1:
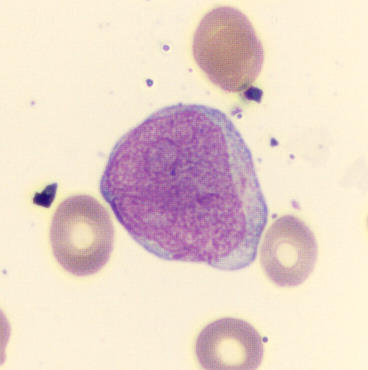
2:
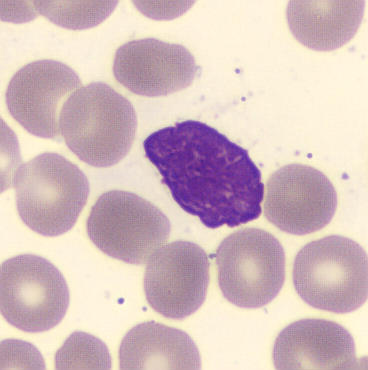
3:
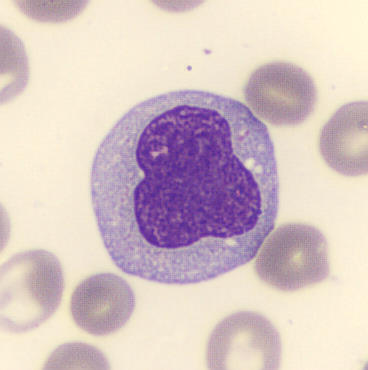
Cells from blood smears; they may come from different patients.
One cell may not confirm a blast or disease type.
1: acute promyelocytic leukemia (AML-M3) cell
2: lysed cell
3: monocyte